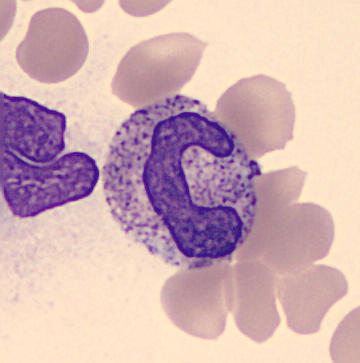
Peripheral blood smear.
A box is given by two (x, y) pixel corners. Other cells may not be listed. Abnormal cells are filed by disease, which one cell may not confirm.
Metamyelocyte: (99, 93)-(262, 272)